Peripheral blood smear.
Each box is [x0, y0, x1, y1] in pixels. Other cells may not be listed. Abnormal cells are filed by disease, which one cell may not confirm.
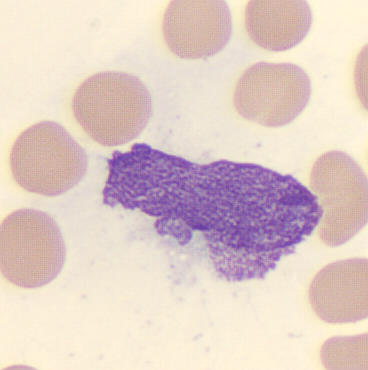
Lysed cell: [104, 140, 320, 301]